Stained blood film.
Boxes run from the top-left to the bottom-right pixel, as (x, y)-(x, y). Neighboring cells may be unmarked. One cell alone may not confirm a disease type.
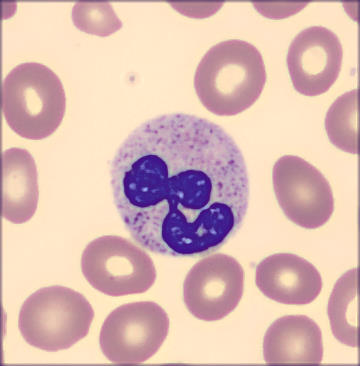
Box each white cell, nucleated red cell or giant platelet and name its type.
Neutrophil: (107, 112)-(250, 260)